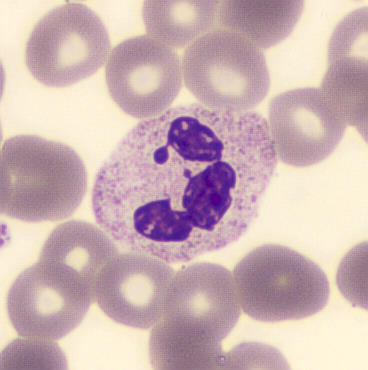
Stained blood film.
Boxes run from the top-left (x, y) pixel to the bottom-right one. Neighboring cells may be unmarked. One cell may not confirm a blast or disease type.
Neutrophil: (90, 99) to (274, 264)